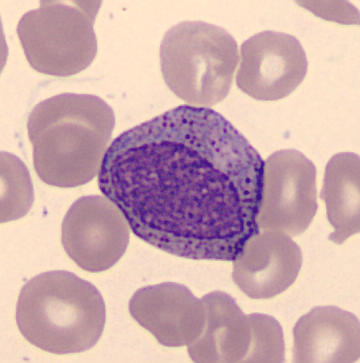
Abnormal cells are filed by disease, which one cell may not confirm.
Microscope photo of a blood film.
This is a myelocyte.